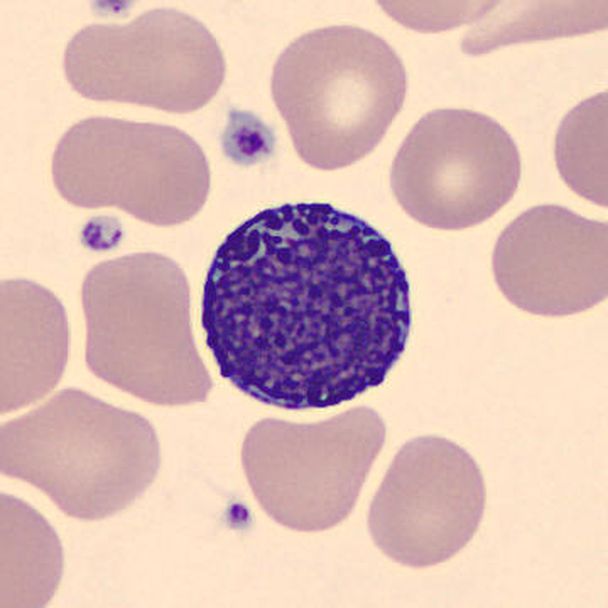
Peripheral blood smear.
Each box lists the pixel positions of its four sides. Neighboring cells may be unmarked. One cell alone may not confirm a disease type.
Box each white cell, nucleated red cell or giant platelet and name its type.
Basophil: left=200, top=196, right=417, bottom=415